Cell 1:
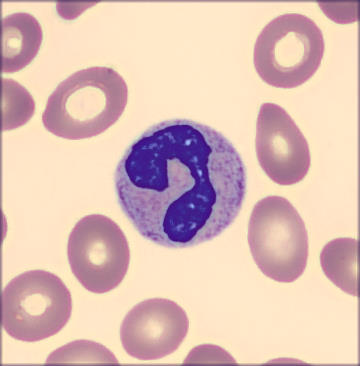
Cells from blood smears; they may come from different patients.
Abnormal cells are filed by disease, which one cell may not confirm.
Neutrophil.
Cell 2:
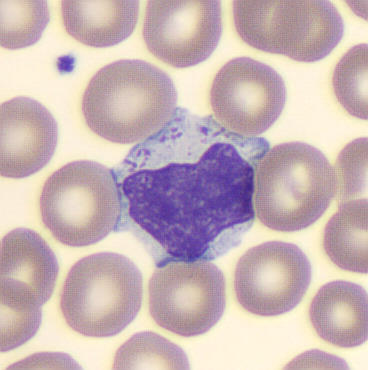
Large granular lymphocyte.
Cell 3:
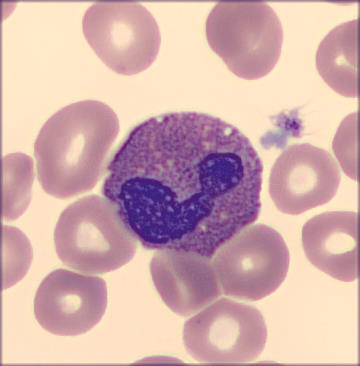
Eosinophil.
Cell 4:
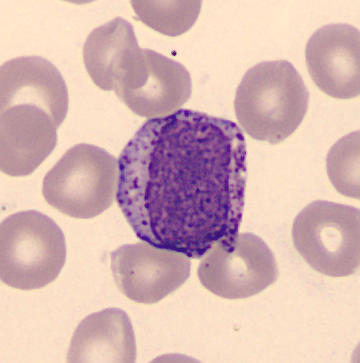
Myelocyte.